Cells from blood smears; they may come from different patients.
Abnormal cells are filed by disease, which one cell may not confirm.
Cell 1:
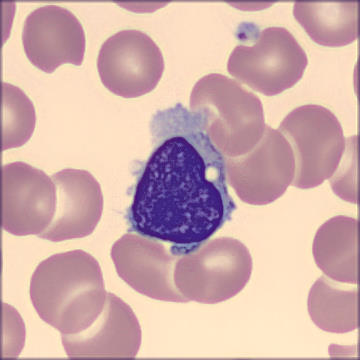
Large granular lymphocyte.
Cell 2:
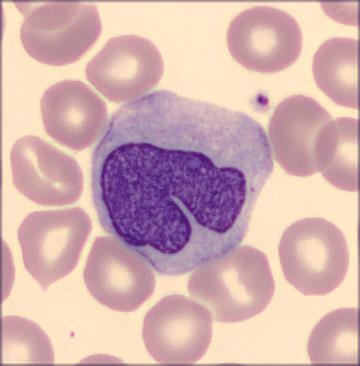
Monocyte.
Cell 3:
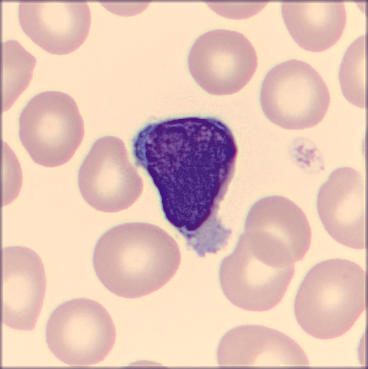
Sézary cell.
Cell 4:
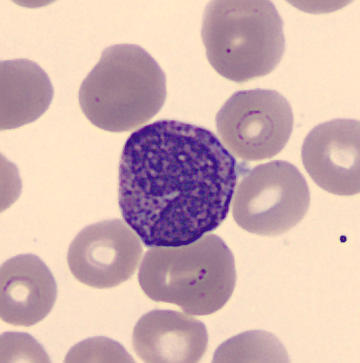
Metamyelocyte.
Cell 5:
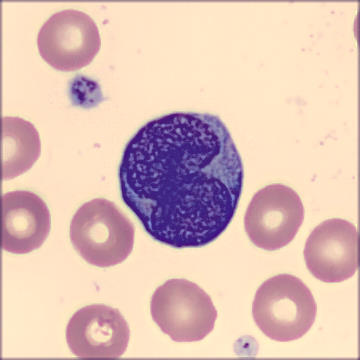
Acute promyelocytic leukemia (AML-M3) cell.
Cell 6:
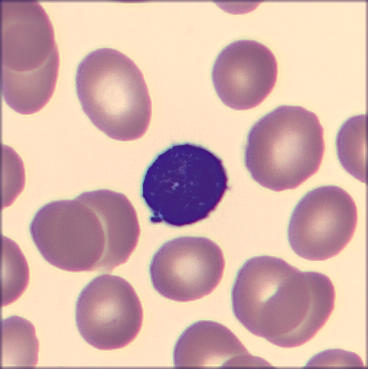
Lymphocyte.
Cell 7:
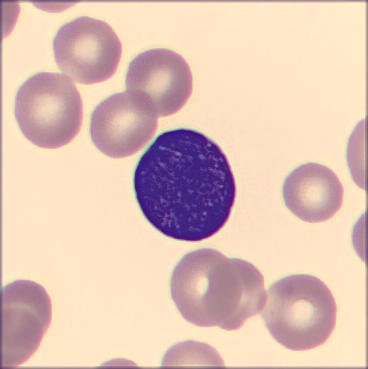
Lymphoblast.
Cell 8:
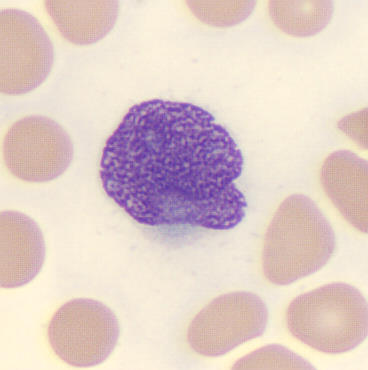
Lysed cell.